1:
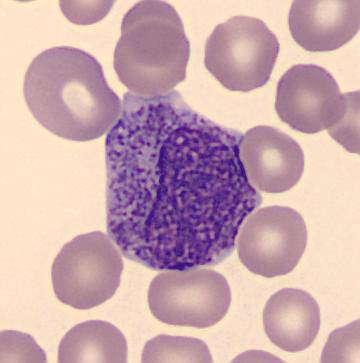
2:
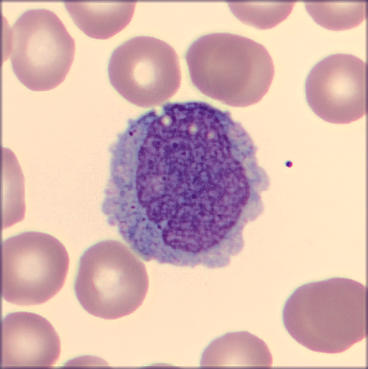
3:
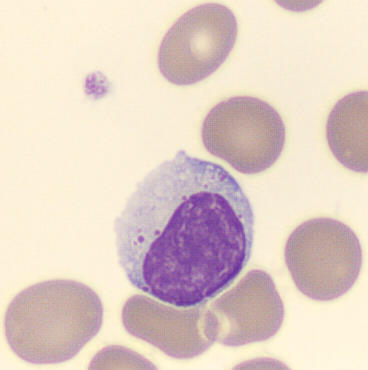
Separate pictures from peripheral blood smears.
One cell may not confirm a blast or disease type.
1: promyelocyte
2: monocyte
3: large granular lymphocyte